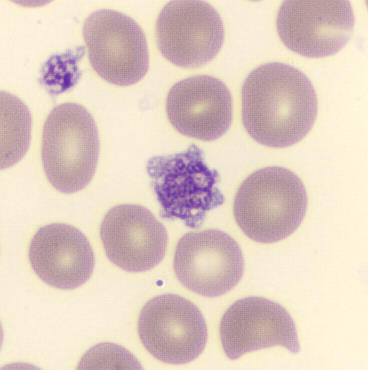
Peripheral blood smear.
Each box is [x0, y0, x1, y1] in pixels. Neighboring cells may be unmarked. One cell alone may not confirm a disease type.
Giant platelet: [146, 146, 225, 226]